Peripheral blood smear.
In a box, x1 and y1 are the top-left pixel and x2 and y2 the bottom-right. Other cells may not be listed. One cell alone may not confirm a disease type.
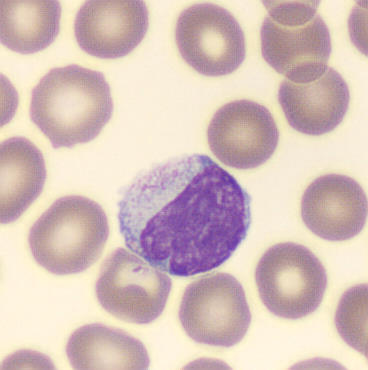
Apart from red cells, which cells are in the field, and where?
Large granular lymphocyte: x1=116 y1=151 x2=254 y2=279